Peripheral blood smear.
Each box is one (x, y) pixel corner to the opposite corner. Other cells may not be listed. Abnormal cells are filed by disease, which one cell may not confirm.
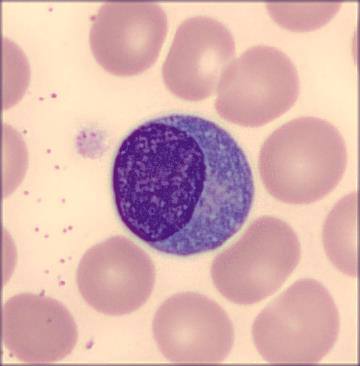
(109, 111) to (255, 259): hyperbasophilic/activated lymphocyte